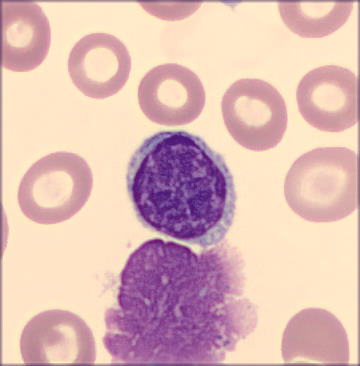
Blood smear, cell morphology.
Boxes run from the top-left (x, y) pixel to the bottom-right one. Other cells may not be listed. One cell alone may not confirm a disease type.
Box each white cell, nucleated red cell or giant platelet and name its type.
Lysed cell: (103, 259) to (252, 366)
Chronic lymphocytic leukemia cell: (125, 127) to (237, 245)